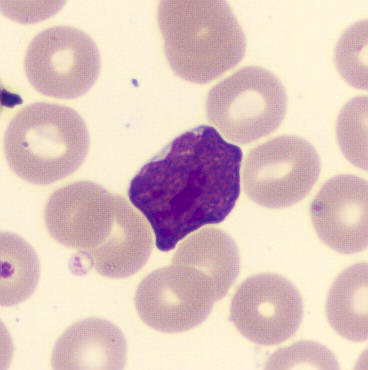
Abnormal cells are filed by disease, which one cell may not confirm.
Blood smear, cell morphology.
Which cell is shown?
This is a follicular lymphoma cell.